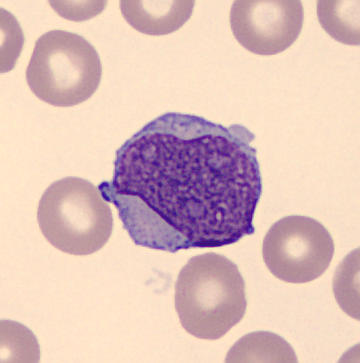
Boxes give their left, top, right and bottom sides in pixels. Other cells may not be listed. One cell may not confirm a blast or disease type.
Microscope photo of a blood film.
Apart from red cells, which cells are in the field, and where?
Myeloblast: left=105, top=109, right=265, bottom=254